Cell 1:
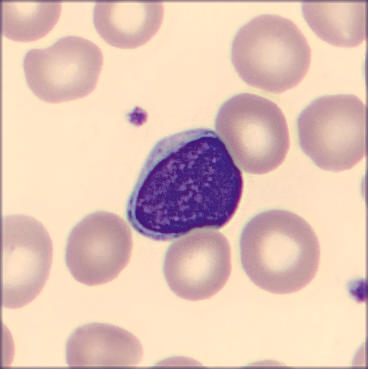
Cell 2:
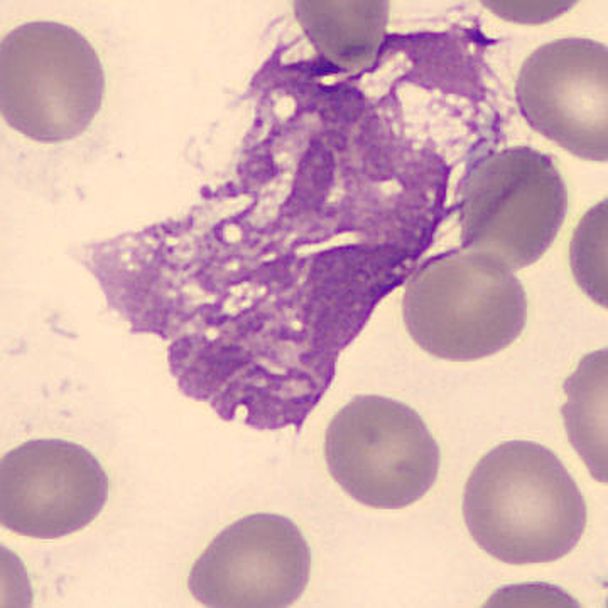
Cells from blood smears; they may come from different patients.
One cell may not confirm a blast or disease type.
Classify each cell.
Cell 1: chronic lymphocytic leukemia cell
Cell 2: lysed cell